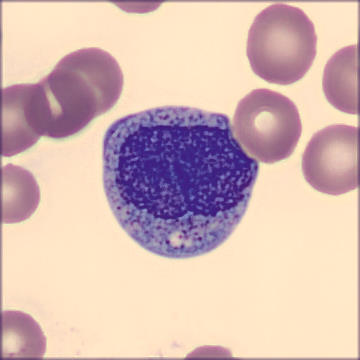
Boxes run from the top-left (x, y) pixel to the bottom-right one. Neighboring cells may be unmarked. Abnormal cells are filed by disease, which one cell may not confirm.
Blood smear, cell morphology.
Acute promyelocytic leukemia (AML-M3) cell: (99, 103) to (259, 260)